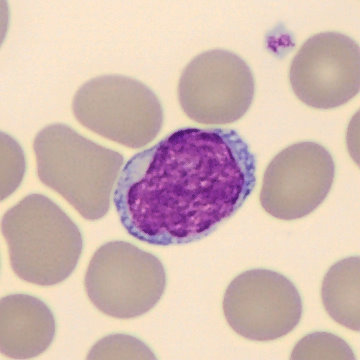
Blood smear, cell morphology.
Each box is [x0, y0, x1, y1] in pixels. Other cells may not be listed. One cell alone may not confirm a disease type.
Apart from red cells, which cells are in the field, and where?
Chronic lymphocytic leukemia cell: [112, 122, 259, 250]